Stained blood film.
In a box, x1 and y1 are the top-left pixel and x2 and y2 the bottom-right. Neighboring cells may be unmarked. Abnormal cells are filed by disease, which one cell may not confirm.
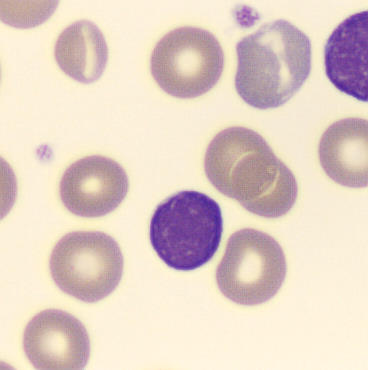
x1=147 y1=188 x2=226 y2=271: follicular lymphoma cell